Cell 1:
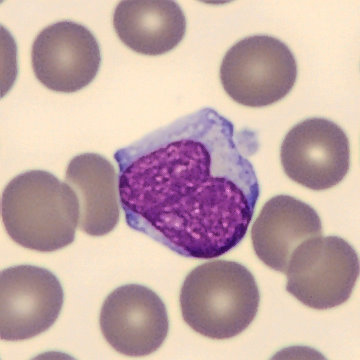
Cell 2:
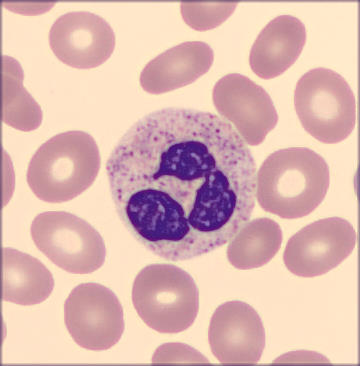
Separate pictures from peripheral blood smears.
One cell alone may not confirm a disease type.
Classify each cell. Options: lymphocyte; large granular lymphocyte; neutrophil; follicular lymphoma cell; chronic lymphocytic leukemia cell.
Cell 1: follicular lymphoma cell
Cell 2: neutrophil